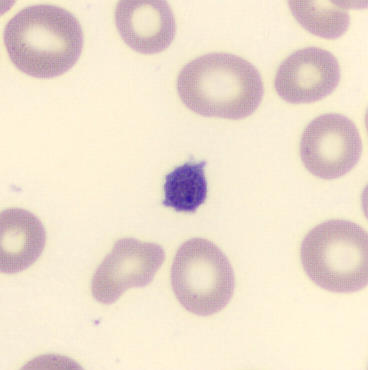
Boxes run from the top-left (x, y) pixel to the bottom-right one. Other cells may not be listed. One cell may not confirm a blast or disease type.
Peripheral blood smear.
Giant platelet: (159, 159) to (211, 214)